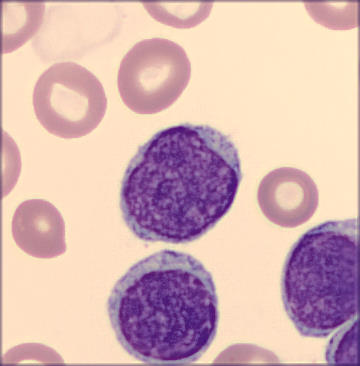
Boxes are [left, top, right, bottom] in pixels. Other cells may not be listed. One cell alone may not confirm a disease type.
Microscope photo of a blood film.
3 cells are marked: chronic lymphocytic leukemia cell (3).
Chronic lymphocytic leukemia cell: [106, 245, 220, 363]
Chronic lymphocytic leukemia cell: [118, 122, 243, 245]
Chronic lymphocytic leukemia cell: [276, 215, 360, 340]